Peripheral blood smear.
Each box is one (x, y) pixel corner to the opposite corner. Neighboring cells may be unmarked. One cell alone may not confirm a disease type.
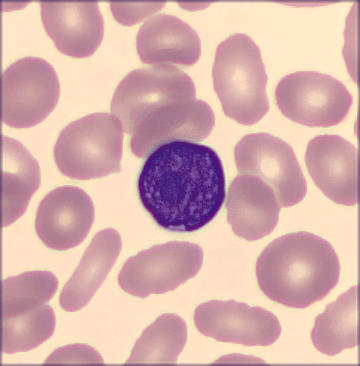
Lymphoblast: (135, 137) to (226, 234)